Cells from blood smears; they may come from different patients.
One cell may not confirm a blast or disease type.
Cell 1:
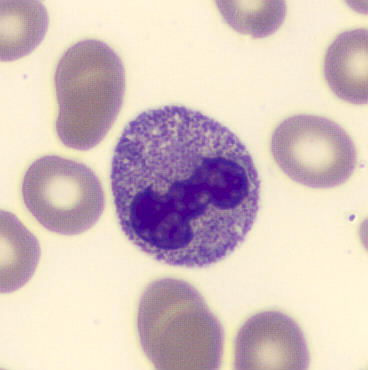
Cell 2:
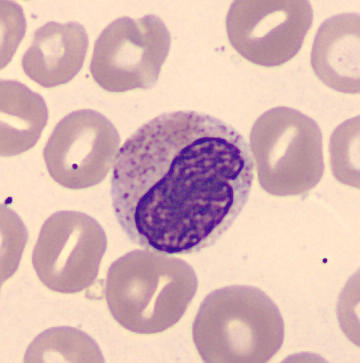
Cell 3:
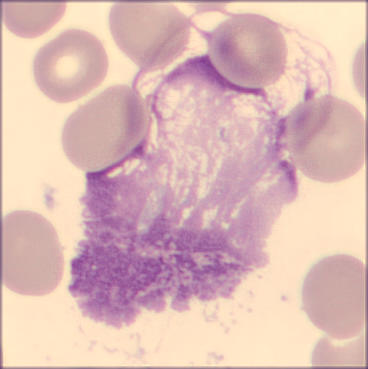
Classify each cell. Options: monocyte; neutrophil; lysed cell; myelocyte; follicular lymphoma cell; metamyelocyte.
Cell 1: neutrophil
Cell 2: metamyelocyte
Cell 3: lysed cell